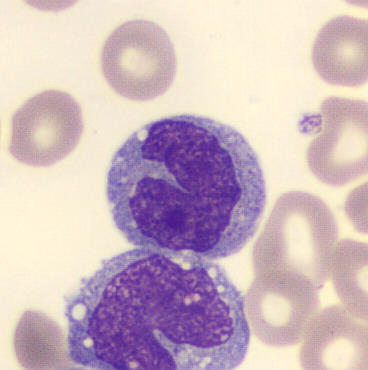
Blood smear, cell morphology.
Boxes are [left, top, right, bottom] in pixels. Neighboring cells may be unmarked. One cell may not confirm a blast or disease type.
Monocyte: [61, 242, 254, 370]
Monocyte: [98, 97, 264, 249]